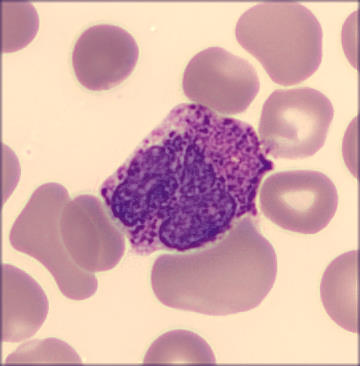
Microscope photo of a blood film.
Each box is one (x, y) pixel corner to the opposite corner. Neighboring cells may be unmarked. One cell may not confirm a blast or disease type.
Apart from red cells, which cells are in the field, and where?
Basophil: (100, 101) to (269, 255)